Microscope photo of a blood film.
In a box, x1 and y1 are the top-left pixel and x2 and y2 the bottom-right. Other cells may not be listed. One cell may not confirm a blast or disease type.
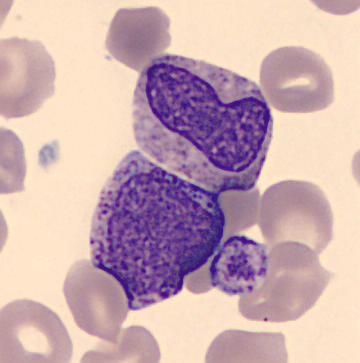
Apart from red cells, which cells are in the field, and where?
Myelocyte: x1=90 y1=154 x2=192 y2=303
Metamyelocyte: x1=129 y1=52 x2=272 y2=193